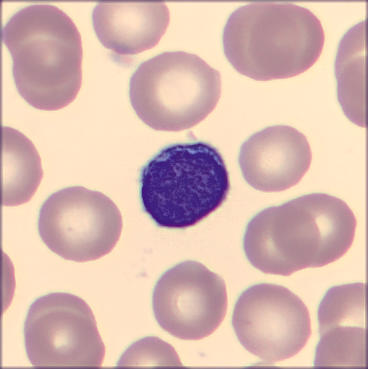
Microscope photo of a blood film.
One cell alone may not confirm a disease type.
Classified as a lymphocyte.